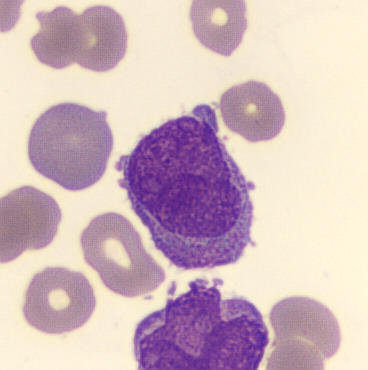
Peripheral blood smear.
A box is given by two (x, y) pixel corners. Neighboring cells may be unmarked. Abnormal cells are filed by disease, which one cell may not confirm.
Acute promyelocytic leukemia (AML-M3) cell: (117, 105)-(259, 271)